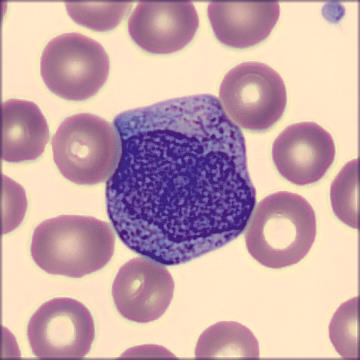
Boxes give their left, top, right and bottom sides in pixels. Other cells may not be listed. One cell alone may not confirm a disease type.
Peripheral blood smear.
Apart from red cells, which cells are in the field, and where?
Acute promyelocytic leukemia (AML-M3) cell: left=102, top=95, right=257, bottom=267